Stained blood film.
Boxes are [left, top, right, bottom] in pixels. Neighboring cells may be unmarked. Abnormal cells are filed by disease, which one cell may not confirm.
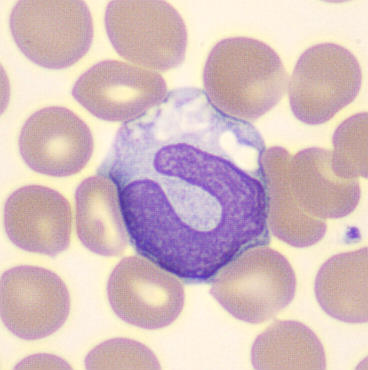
Monocyte: [100, 83, 280, 290]